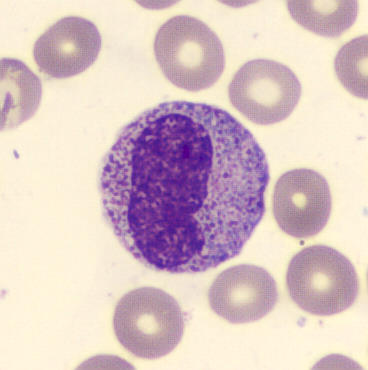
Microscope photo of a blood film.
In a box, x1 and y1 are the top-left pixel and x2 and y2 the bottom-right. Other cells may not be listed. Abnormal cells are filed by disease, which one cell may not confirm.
Metamyelocyte: x1=93 y1=97 x2=271 y2=276